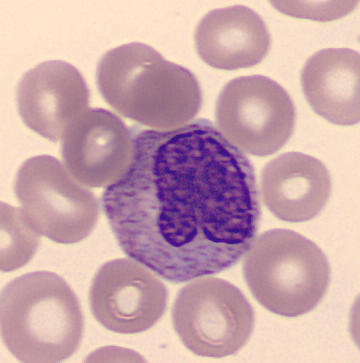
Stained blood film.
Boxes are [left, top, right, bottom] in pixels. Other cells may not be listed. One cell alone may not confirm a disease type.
[101, 119, 262, 283]: metamyelocyte